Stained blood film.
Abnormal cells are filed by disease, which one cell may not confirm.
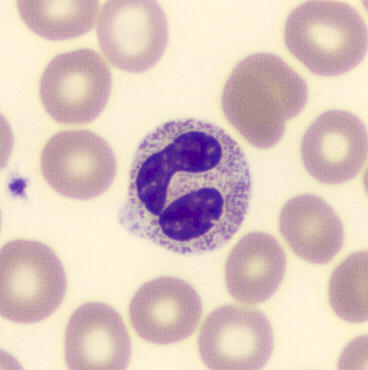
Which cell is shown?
Neutrophil.